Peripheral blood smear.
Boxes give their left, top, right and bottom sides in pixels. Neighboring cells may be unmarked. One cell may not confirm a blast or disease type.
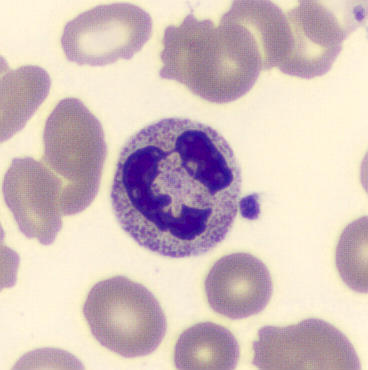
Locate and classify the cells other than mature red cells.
Neutrophil: left=107, top=114, right=245, bottom=262